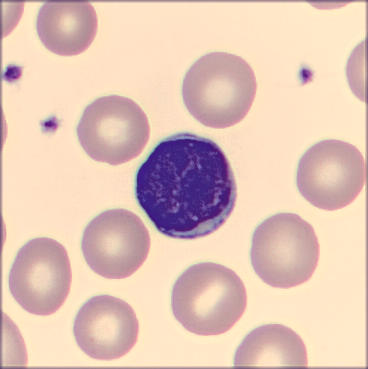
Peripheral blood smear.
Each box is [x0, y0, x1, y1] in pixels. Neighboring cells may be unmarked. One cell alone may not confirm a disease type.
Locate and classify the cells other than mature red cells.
Chronic lymphocytic leukemia cell: [133, 129, 238, 240]